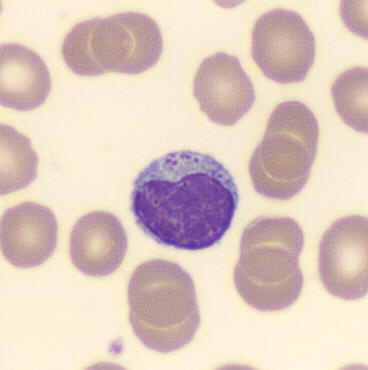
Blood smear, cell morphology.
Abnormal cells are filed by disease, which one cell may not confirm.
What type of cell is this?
This is a large granular lymphocyte.